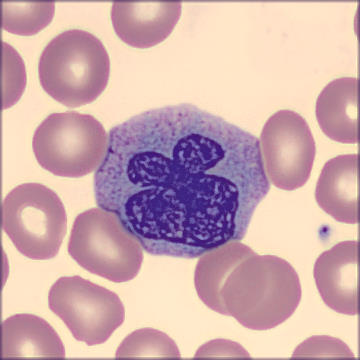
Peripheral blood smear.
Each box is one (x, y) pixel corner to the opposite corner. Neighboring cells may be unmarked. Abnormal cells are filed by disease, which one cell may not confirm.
Monocyte: (91, 101) to (271, 261)